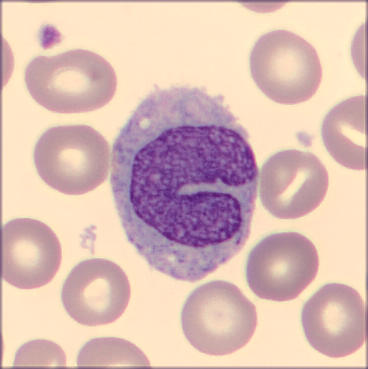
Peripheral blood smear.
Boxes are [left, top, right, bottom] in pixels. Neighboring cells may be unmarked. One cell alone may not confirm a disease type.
[107, 81, 259, 284]: monocyte